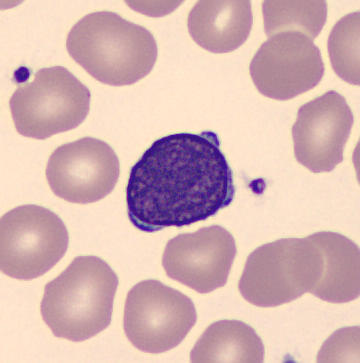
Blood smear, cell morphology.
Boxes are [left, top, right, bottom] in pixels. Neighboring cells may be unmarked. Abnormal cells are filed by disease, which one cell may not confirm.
[124, 129, 235, 234]: Sézary cell